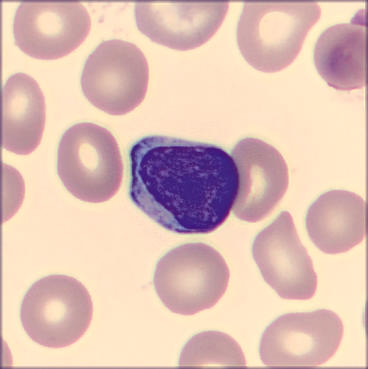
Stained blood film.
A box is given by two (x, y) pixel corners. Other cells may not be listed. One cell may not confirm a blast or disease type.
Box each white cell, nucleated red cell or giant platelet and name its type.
Chronic lymphocytic leukemia cell: (127, 131)-(241, 236)